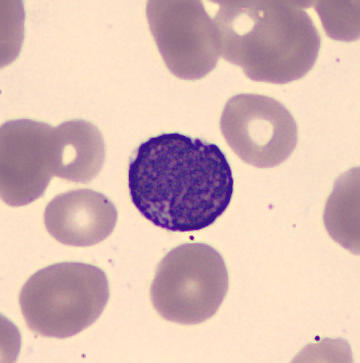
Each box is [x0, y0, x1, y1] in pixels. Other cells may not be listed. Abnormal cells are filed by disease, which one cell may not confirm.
Peripheral blood smear.
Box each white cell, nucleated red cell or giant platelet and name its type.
Acute promyelocytic leukemia (AML-M3) cell: [125, 130, 235, 234]